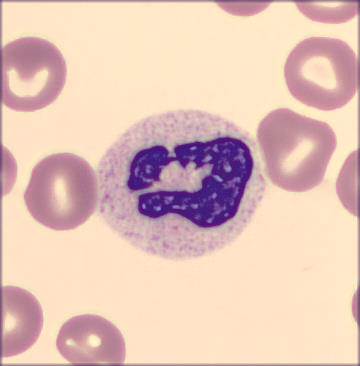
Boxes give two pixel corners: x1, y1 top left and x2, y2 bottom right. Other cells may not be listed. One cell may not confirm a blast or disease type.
Microscope photo of a blood film.
x1=95 y1=106 x2=265 y2=262: neutrophil